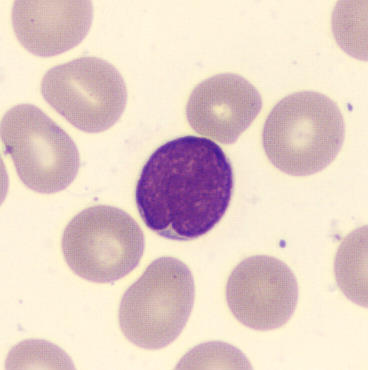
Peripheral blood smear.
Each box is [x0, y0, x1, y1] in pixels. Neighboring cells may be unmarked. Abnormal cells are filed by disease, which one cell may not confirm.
[134, 134, 236, 242]: mantle cell lymphoma cell